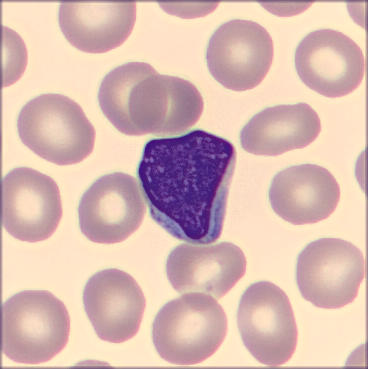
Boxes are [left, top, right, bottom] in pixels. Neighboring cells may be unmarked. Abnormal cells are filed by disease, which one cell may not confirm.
Peripheral blood smear.
[135, 126, 237, 243]: chronic lymphocytic leukemia cell